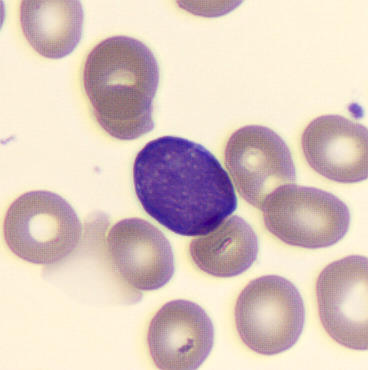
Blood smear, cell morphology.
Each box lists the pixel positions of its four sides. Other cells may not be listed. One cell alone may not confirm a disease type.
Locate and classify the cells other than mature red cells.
Lymphoblast: left=128, top=132, right=240, bottom=238